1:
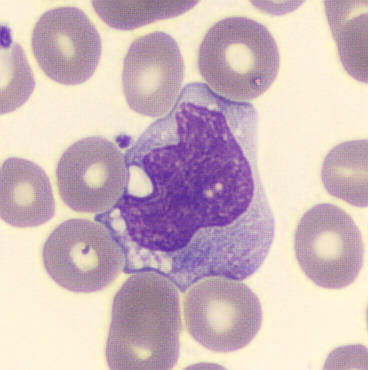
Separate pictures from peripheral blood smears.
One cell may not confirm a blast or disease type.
Monocyte.
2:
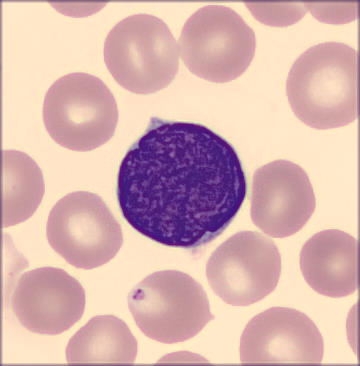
Sézary cell.